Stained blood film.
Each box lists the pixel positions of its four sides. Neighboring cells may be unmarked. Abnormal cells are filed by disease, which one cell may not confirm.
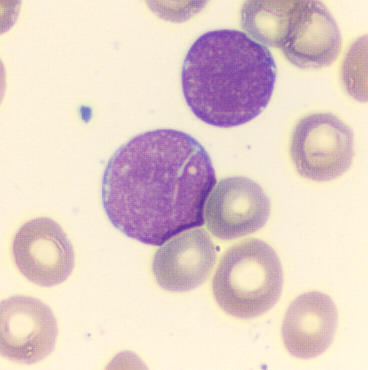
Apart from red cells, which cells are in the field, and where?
Lymphoblast: left=98, top=125, right=217, bottom=247
Lymphoblast: left=179, top=27, right=276, bottom=130